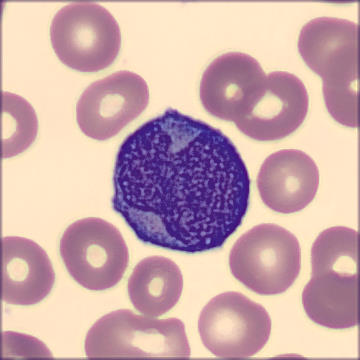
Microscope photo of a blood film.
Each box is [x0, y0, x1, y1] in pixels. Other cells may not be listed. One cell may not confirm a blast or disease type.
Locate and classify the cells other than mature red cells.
Acute promyelocytic leukemia (AML-M3) cell: [110, 108, 253, 255]